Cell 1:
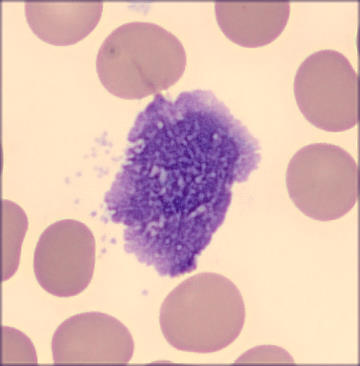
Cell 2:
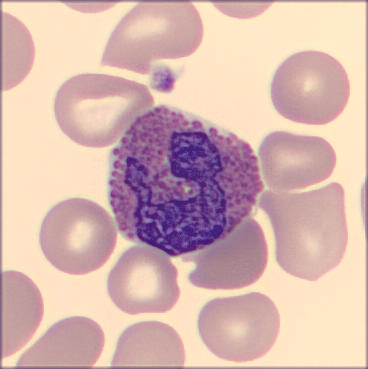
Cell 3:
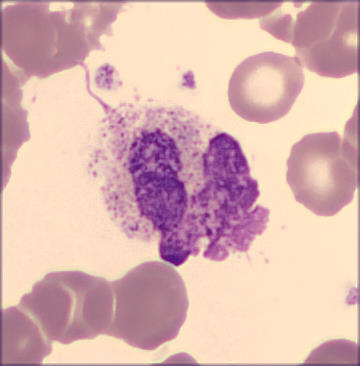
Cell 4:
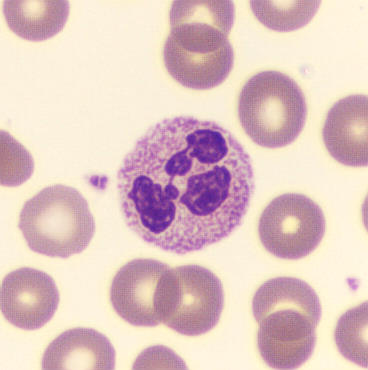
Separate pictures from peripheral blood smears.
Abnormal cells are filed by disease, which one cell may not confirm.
Cell 1: lysed cell
Cell 2: eosinophil
Cell 3: lysed cell
Cell 4: neutrophil